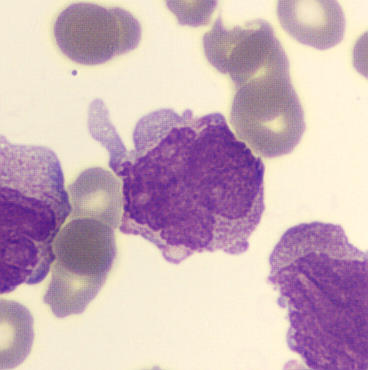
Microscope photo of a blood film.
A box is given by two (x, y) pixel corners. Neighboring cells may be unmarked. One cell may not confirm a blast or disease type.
Acute promyelocytic leukemia (AML-M3) cell: (118, 106)-(267, 264)
Acute promyelocytic leukemia (AML-M3) cell: (253, 231)-(368, 370)